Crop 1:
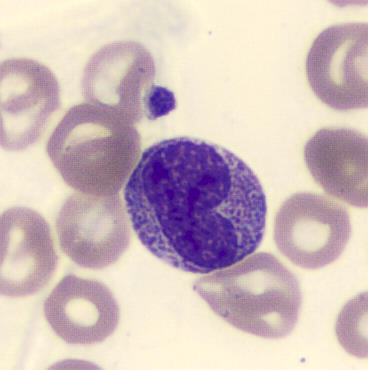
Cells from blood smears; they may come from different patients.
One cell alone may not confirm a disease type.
Metamyelocyte.
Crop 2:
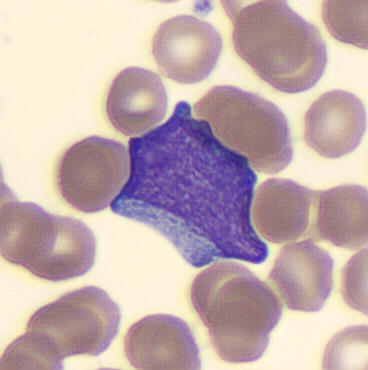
Myeloblast.